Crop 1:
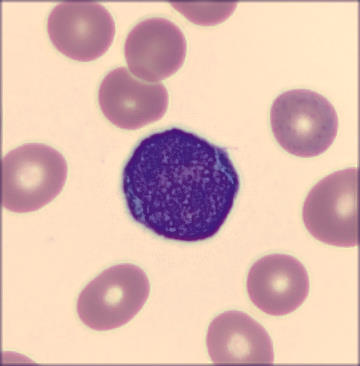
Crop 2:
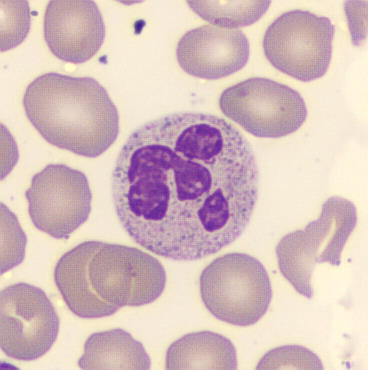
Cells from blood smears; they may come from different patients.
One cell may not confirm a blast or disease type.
Crop 1: lymphoblast
Crop 2: neutrophil